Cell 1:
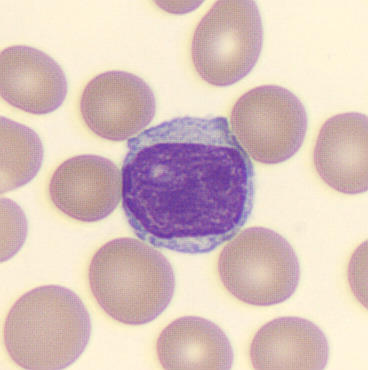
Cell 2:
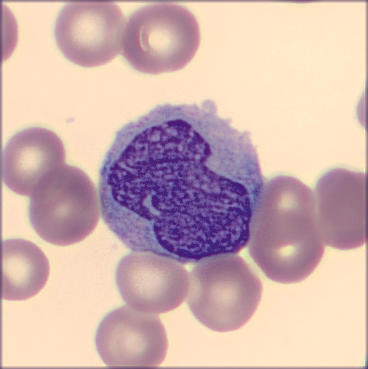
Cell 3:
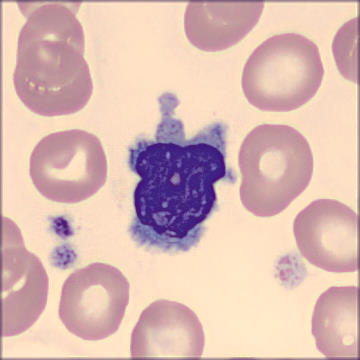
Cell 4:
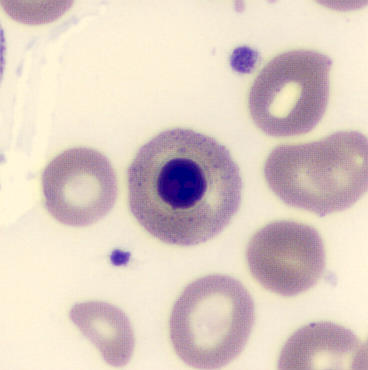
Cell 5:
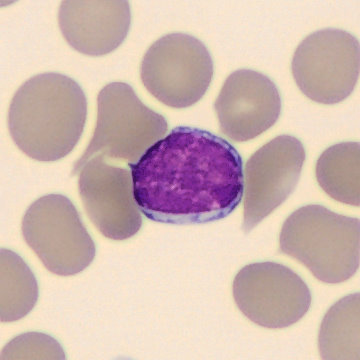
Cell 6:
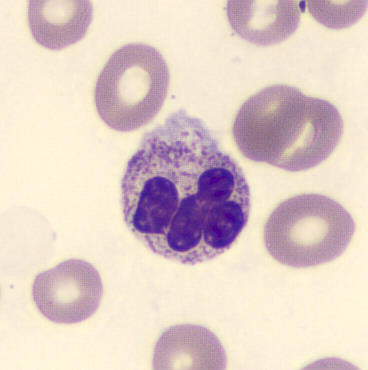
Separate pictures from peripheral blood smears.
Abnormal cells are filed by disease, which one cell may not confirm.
Cell 1: mantle cell lymphoma cell
Cell 2: monocyte
Cell 3: large granular lymphocyte
Cell 4: erythroblast
Cell 5: chronic lymphocytic leukemia cell
Cell 6: neutrophil